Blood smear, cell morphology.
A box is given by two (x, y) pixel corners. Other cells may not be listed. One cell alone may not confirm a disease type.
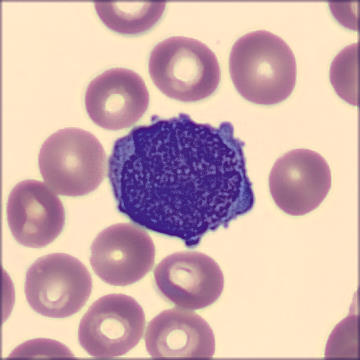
(106, 111)-(255, 244): acute promyelocytic leukemia (AML-M3) cell